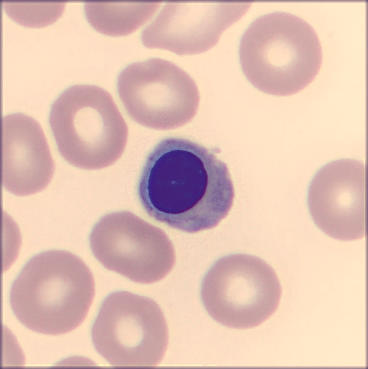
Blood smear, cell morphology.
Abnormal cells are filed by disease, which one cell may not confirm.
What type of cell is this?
The cell is an erythroblast.